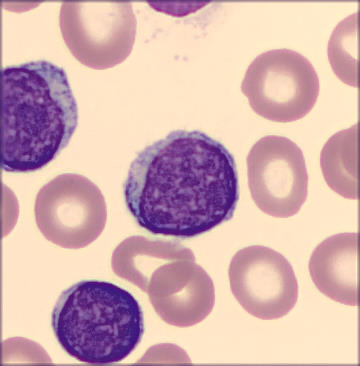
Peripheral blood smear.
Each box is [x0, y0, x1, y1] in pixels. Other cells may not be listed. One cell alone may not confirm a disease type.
3 cells are marked: chronic lymphocytic leukemia cell (3).
[0, 65, 70, 167]: chronic lymphocytic leukemia cell
[49, 279, 144, 364]: chronic lymphocytic leukemia cell
[123, 127, 239, 238]: chronic lymphocytic leukemia cell